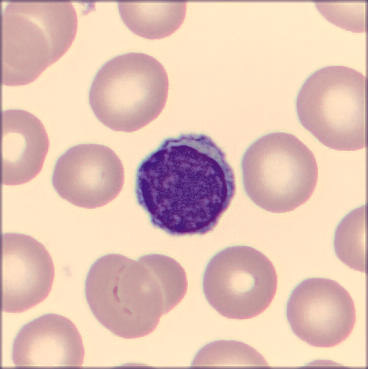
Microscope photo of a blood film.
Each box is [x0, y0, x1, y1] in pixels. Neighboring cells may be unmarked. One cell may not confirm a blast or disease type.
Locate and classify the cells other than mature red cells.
Lymphocyte: [133, 131, 236, 238]